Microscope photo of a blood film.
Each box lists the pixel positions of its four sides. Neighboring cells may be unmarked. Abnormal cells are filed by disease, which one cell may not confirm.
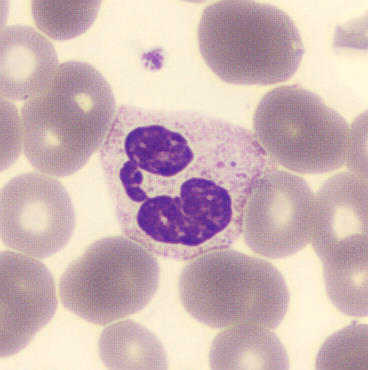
Neutrophil: left=100, top=102, right=264, bottom=263